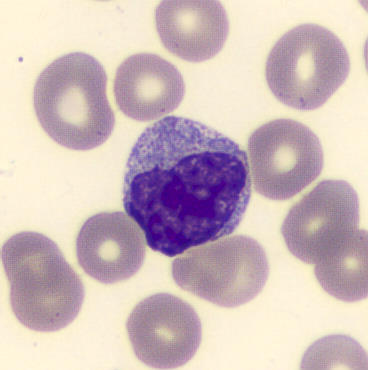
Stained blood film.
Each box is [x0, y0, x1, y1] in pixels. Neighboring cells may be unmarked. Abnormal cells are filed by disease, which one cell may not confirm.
Myelocyte: [121, 112, 255, 258]